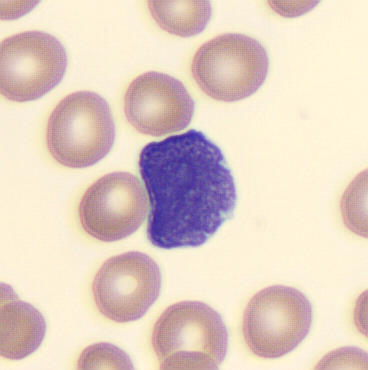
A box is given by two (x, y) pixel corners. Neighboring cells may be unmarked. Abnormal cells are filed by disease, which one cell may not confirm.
Microscope photo of a blood film.
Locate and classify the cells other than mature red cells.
Lymphoblast: (135, 125)-(241, 251)